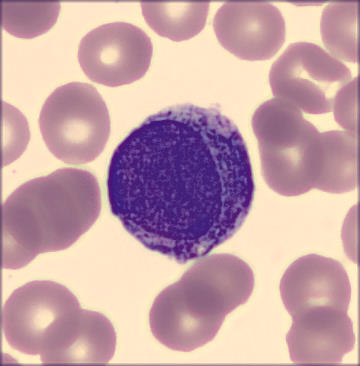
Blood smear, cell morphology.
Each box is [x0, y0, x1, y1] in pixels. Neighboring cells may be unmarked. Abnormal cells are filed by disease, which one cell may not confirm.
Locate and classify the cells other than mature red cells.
Acute promyelocytic leukemia (AML-M3) cell: [105, 103, 255, 263]